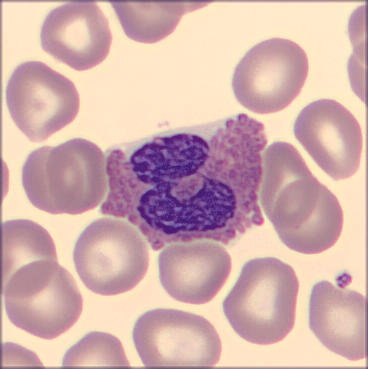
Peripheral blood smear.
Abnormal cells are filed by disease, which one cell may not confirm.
Eosinophil.